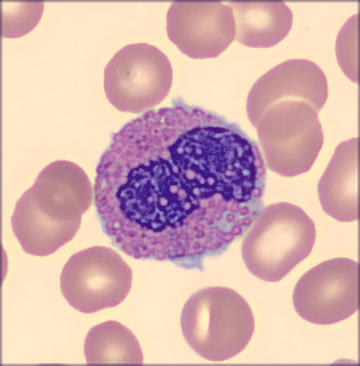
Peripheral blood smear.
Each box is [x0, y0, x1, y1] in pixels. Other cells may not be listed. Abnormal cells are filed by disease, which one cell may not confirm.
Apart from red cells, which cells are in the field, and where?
Eosinophil: [90, 99, 267, 272]